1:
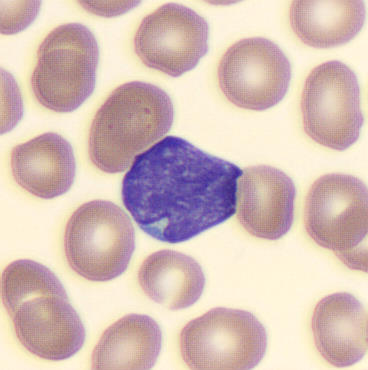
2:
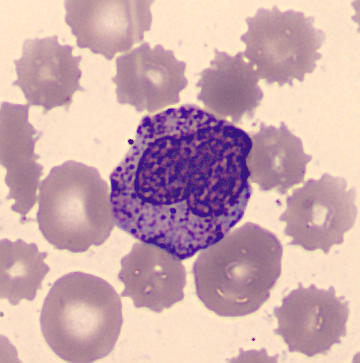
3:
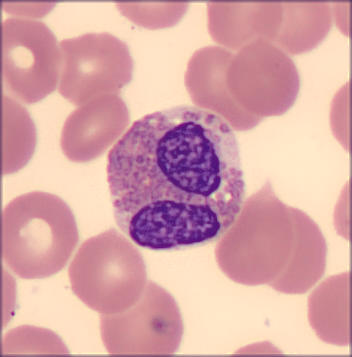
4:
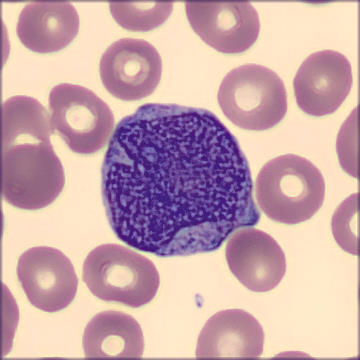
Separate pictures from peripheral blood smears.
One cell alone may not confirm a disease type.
1: lymphoblast
2: metamyelocyte
3: eosinophil
4: acute promyelocytic leukemia (AML-M3) cell